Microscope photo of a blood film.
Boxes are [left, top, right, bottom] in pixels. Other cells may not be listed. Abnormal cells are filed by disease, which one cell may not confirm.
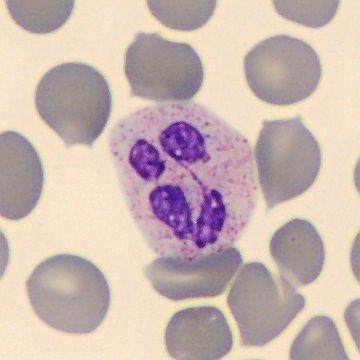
Neutrophil: [106, 96, 258, 282]